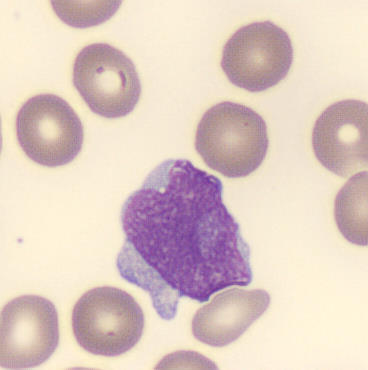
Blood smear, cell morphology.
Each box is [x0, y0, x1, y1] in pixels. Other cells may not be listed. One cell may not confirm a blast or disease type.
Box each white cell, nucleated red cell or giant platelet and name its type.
Undifferentiated blast: [114, 153, 255, 323]